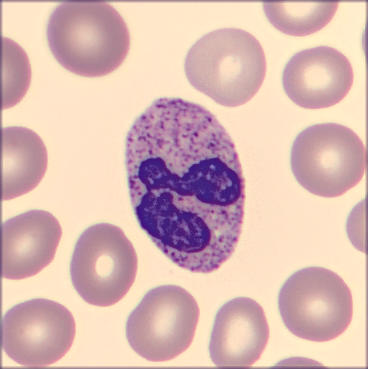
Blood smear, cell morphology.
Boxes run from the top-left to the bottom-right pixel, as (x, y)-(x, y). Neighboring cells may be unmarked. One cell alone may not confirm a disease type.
(122, 99)-(249, 274): neutrophil